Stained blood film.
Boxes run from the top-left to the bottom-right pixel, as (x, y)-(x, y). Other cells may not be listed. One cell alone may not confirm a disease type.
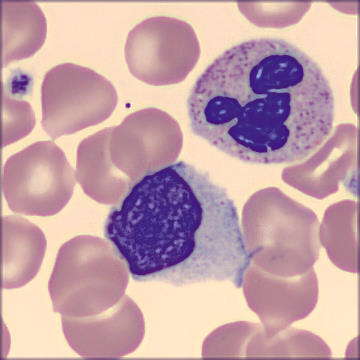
Large granular lymphocyte: (103, 159)-(245, 287)